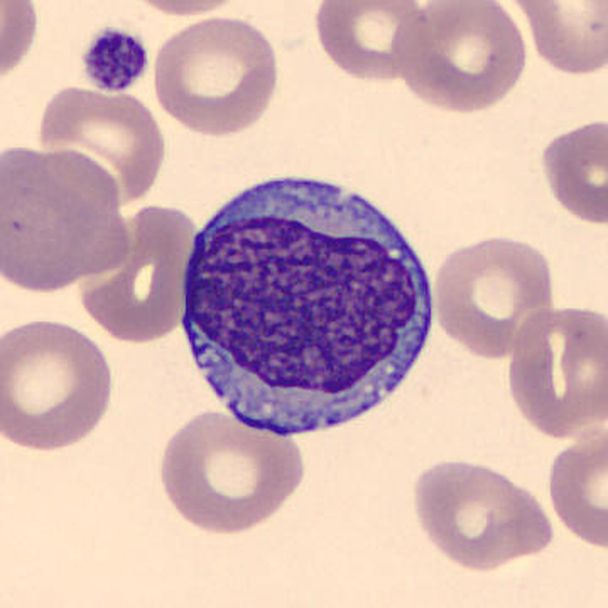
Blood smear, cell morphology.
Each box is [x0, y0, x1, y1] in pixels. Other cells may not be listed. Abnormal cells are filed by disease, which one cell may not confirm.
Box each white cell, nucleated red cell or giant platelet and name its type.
Monoblast: [179, 175, 436, 437]